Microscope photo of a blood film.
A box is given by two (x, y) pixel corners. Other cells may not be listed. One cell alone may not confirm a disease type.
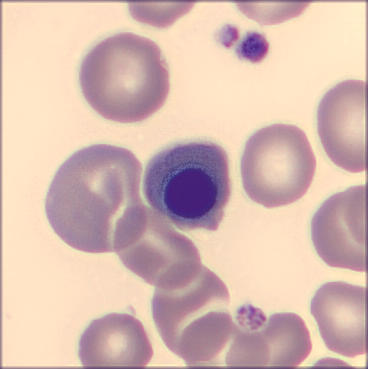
Erythroblast: (142, 140)-(232, 233)